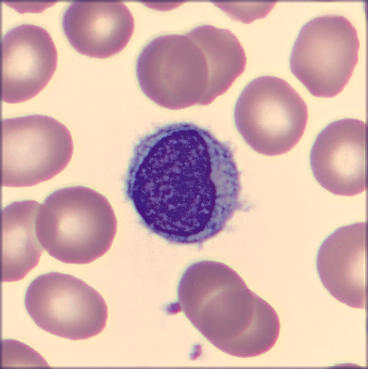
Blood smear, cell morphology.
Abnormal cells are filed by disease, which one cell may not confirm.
The cell is a lymphocyte.